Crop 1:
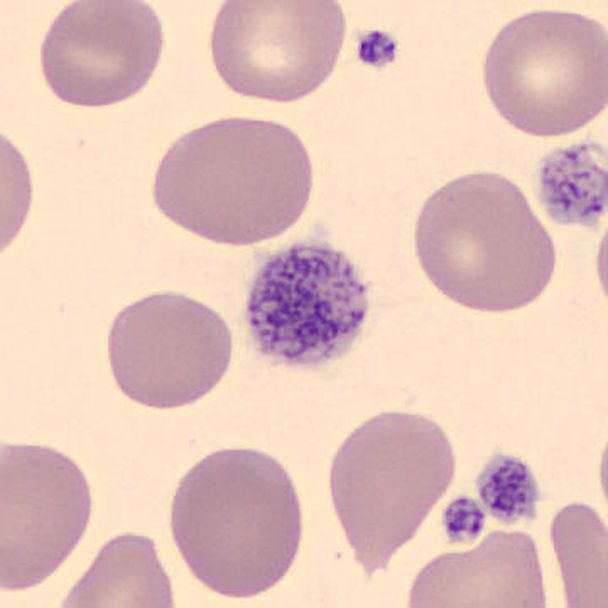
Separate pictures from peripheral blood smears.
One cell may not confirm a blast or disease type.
Giant platelet.
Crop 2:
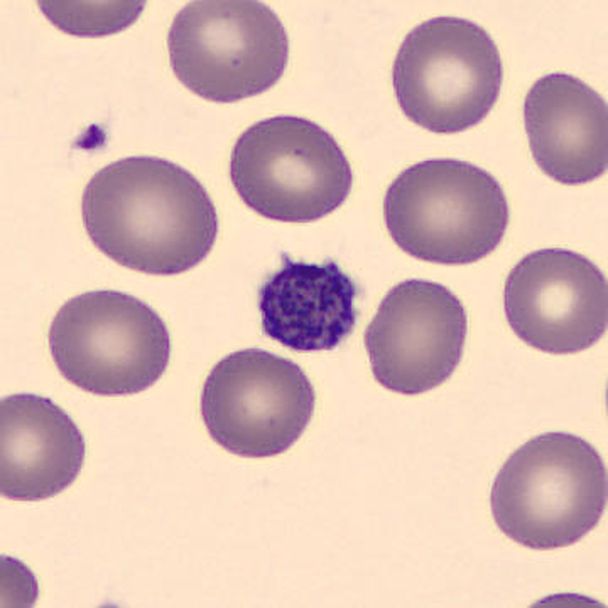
Giant platelet.